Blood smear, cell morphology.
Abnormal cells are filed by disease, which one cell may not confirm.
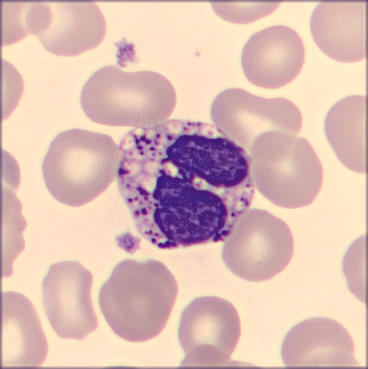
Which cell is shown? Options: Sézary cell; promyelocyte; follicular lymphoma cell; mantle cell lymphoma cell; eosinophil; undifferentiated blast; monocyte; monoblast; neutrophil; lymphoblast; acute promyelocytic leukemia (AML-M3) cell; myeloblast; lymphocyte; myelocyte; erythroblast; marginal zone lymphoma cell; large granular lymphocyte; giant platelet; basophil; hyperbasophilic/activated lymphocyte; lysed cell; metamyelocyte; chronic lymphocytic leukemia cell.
The cell is a basophil.